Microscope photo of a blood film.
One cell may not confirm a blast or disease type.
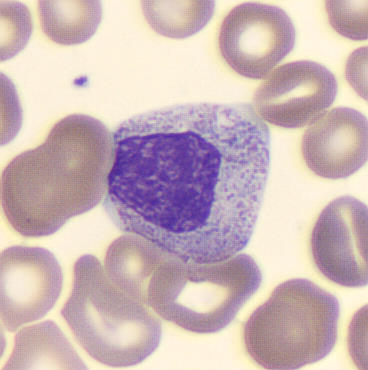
Cell type: myelocyte.